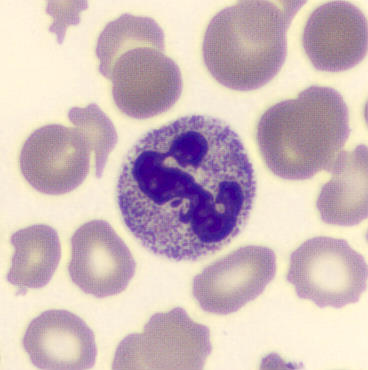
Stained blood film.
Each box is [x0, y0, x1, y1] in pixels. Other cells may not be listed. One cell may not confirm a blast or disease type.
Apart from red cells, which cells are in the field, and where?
Neutrophil: [114, 112, 259, 265]